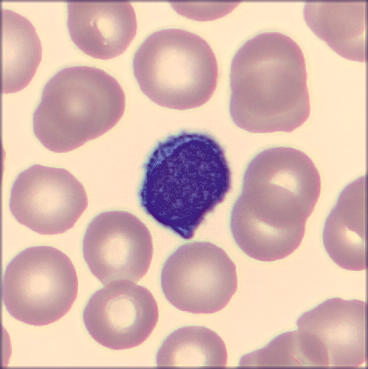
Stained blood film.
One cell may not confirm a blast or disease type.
Classified as a lymphocyte.